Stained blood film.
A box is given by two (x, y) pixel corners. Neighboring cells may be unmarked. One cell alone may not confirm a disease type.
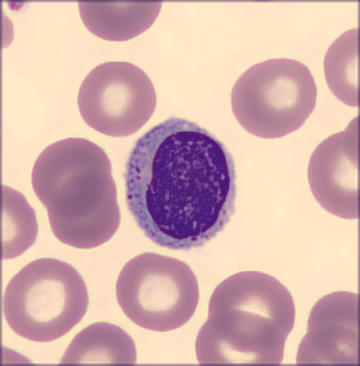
Large granular lymphocyte: (123, 116)-(237, 252)